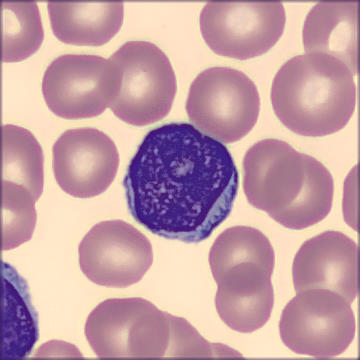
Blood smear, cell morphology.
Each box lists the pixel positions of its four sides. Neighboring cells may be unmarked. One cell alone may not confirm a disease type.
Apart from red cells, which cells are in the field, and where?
Chronic lymphocytic leukemia cell: left=0, top=251, right=41, bottom=359
Chronic lymphocytic leukemia cell: left=123, top=120, right=239, bottom=245